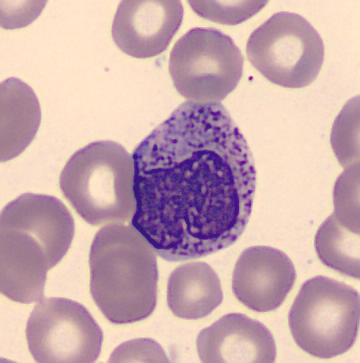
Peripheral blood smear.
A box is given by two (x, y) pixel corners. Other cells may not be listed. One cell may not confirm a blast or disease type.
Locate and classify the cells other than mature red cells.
Metamyelocyte: (126, 98)-(259, 262)